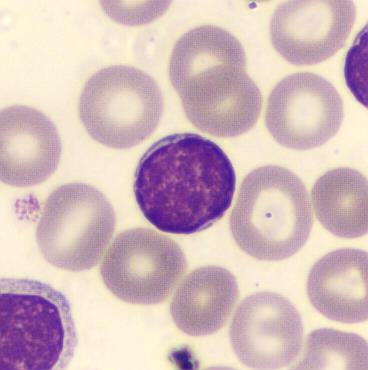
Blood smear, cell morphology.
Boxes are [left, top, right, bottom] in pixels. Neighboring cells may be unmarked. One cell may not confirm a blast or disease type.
Mantle cell lymphoma cell: [131, 130, 238, 236]